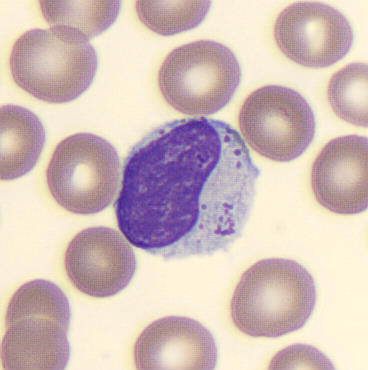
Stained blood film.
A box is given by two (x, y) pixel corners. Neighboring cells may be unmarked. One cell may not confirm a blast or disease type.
Large granular lymphocyte: (111, 112)-(260, 263)